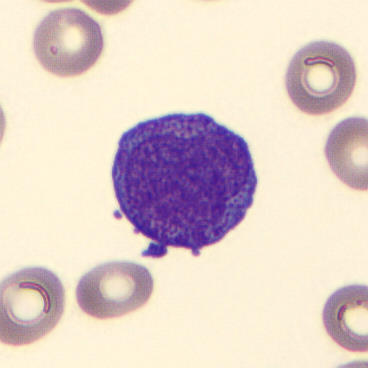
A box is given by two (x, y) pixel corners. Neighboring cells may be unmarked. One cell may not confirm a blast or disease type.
Microscope photo of a blood film.
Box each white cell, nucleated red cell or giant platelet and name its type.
Acute promyelocytic leukemia (AML-M3) cell: (109, 105)-(261, 257)